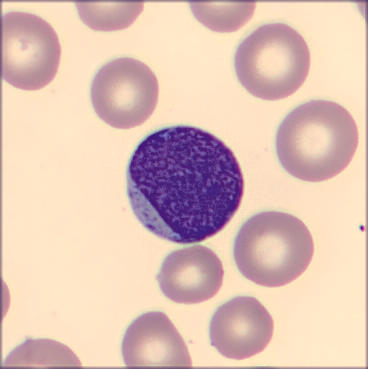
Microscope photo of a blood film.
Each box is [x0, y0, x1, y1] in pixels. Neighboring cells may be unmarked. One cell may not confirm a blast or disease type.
Undifferentiated blast: [124, 123, 245, 243]